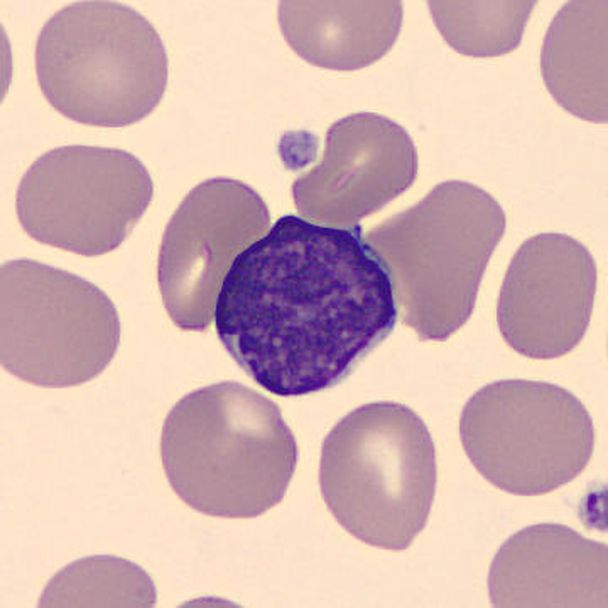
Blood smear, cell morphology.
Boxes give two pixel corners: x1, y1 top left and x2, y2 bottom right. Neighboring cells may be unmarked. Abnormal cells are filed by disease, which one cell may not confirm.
Chronic lymphocytic leukemia cell: x1=213 y1=212 x2=398 y2=398